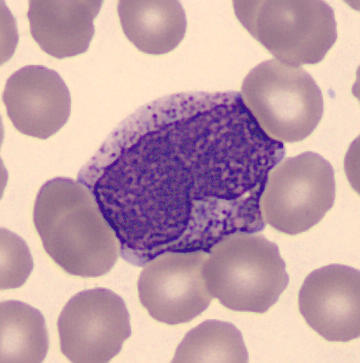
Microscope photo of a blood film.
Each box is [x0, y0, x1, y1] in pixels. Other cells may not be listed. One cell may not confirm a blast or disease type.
Promyelocyte: [77, 85, 284, 267]